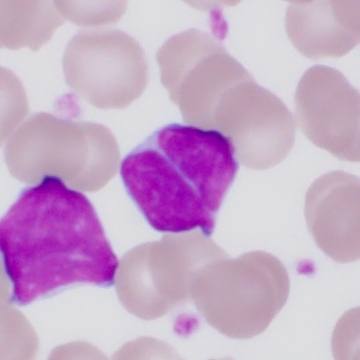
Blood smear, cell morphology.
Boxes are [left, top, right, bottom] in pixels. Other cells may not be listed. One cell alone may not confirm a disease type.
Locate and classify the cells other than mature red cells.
Follicular lymphoma cell: [0, 174, 116, 303]
Follicular lymphoma cell: [121, 121, 238, 234]